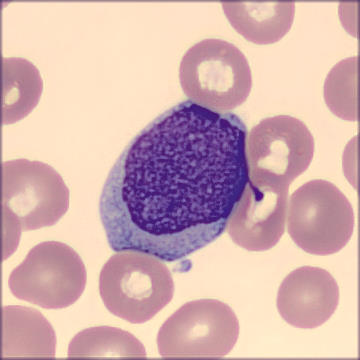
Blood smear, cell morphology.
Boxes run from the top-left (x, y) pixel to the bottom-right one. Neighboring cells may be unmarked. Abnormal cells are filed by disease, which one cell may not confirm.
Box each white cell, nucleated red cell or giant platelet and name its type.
Undifferentiated blast: (97, 98) to (251, 266)